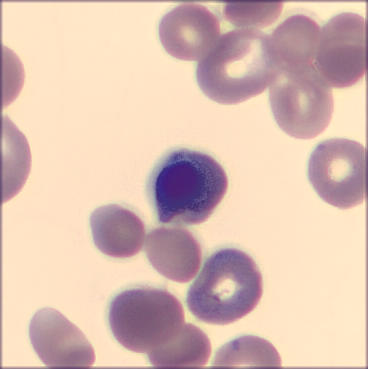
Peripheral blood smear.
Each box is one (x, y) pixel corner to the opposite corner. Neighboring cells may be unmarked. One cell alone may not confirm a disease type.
(145, 146) to (229, 225): erythroblast